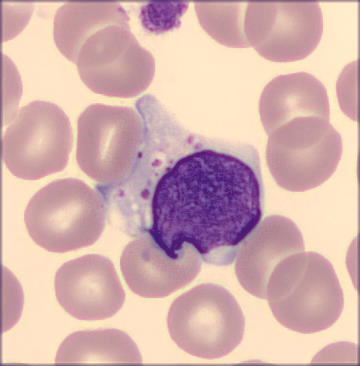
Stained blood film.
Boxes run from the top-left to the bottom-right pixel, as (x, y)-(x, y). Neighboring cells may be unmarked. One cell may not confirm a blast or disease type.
Large granular lymphocyte: (135, 123)-(262, 266)
Lysed cell: (138, 0)-(189, 34)